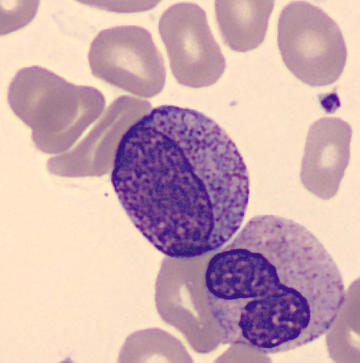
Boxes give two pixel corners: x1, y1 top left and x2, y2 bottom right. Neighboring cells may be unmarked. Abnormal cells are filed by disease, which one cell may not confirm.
Blood smear, cell morphology.
x1=109 y1=105 x2=250 y2=259: myelocyte